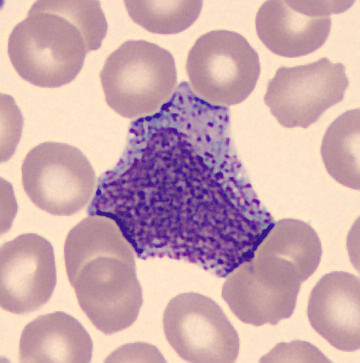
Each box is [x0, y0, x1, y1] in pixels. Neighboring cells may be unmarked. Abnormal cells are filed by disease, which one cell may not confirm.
Blood smear, cell morphology.
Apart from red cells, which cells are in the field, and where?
Large granular lymphocyte: [87, 81, 269, 278]